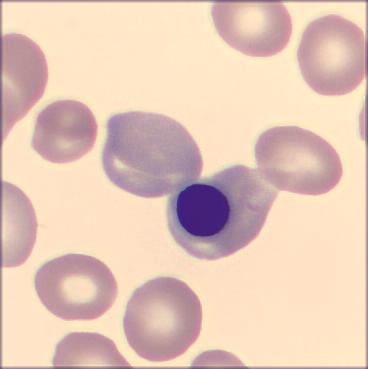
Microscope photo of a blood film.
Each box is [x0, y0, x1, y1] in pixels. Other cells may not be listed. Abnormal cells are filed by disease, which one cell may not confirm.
Erythroblast: [166, 163, 276, 260]